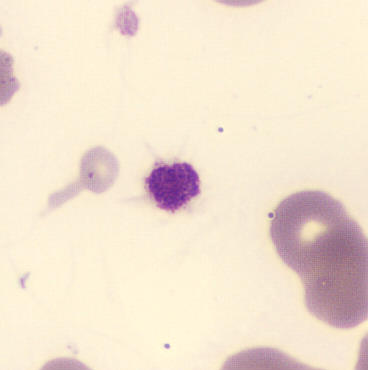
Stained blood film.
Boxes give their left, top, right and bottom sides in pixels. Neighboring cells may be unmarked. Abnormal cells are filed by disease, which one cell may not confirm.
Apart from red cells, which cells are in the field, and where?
Giant platelet: left=141, top=160, right=205, bottom=213